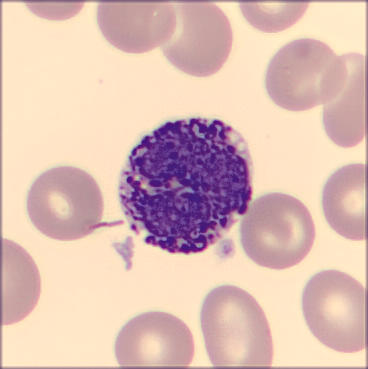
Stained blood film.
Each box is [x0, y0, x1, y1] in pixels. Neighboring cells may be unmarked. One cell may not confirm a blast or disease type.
Basophil: [116, 114, 254, 256]